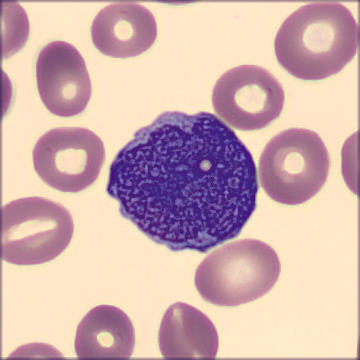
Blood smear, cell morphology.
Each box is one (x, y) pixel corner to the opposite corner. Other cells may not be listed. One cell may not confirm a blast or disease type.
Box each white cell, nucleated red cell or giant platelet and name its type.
Acute promyelocytic leukemia (AML-M3) cell: (105, 108) to (260, 254)